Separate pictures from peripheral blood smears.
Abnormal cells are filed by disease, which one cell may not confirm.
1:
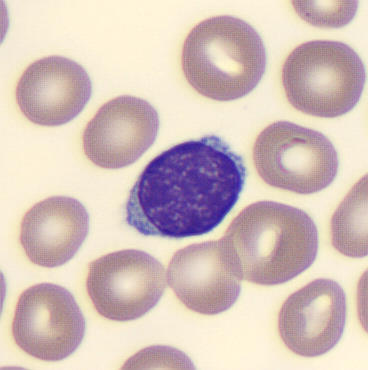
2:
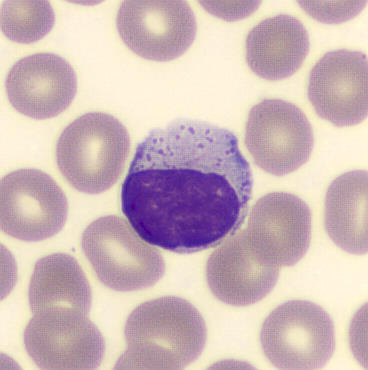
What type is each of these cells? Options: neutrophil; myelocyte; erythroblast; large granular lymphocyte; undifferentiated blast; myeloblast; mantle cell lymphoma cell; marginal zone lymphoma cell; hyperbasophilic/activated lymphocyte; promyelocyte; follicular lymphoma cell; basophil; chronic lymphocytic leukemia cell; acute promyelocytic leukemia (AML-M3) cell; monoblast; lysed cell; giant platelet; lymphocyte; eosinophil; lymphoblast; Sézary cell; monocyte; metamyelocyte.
1: chronic lymphocytic leukemia cell
2: large granular lymphocyte